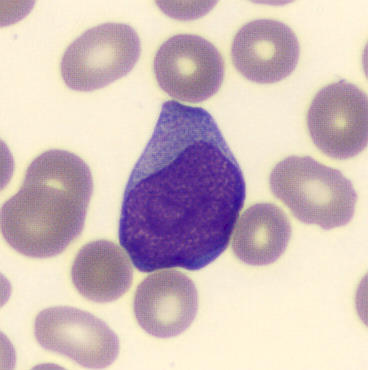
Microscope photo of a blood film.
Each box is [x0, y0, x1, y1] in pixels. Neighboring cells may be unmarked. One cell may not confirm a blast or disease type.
[113, 99, 249, 275]: undifferentiated blast